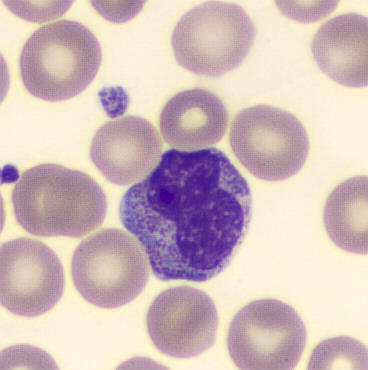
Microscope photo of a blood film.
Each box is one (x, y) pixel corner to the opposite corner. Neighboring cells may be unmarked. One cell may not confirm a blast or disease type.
Metamyelocyte: (118, 142) to (256, 285)